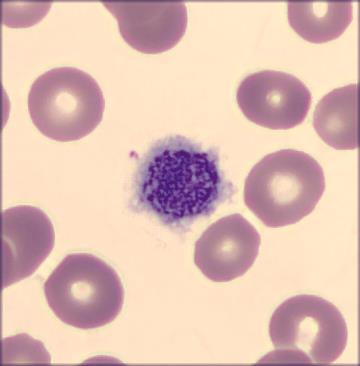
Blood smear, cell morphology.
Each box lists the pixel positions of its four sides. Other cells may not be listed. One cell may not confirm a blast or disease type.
left=127, top=133, right=222, bottom=235: giant platelet